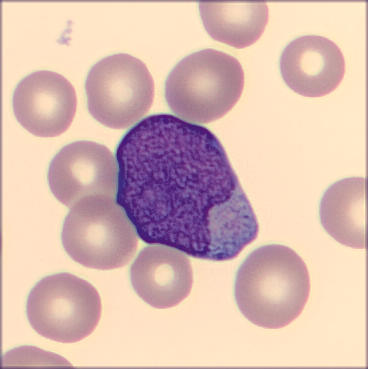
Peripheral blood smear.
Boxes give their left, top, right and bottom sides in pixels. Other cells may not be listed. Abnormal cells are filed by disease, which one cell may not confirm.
Undifferentiated blast: left=112, top=113, right=258, bottom=263